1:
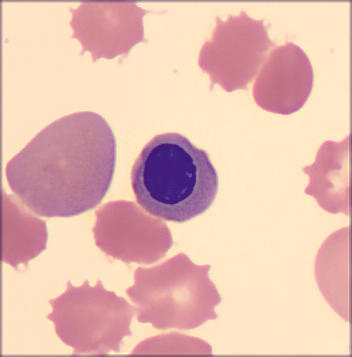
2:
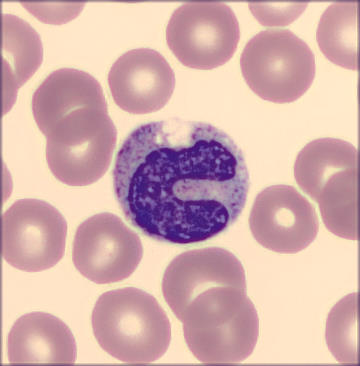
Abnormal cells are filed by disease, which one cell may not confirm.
Cells from blood smears; they may come from different patients.
1: erythroblast
2: metamyelocyte